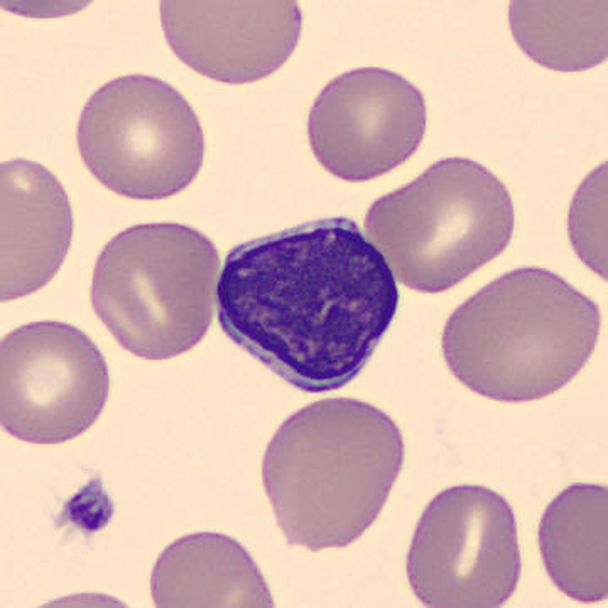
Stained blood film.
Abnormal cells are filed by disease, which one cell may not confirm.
This is a chronic lymphocytic leukemia cell.